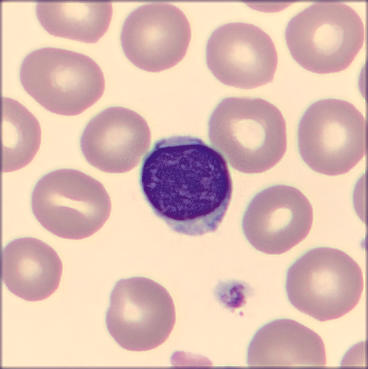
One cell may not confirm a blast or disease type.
Stained blood film.
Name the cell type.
Chronic lymphocytic leukemia cell.